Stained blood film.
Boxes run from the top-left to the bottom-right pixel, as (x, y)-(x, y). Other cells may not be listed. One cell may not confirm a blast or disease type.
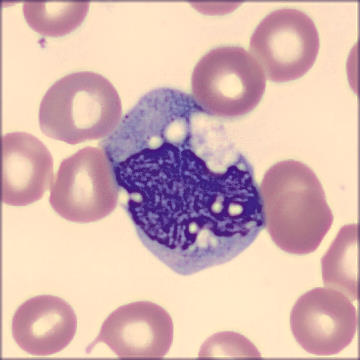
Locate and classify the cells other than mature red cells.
Monocyte: (103, 84)-(264, 279)